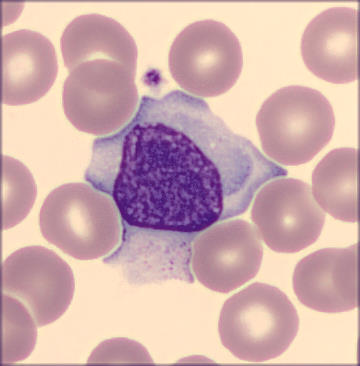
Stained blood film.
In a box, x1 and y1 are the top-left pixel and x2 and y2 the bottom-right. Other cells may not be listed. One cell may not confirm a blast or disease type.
Hyperbasophilic/activated lymphocyte: x1=84 y1=90 x2=261 y2=286